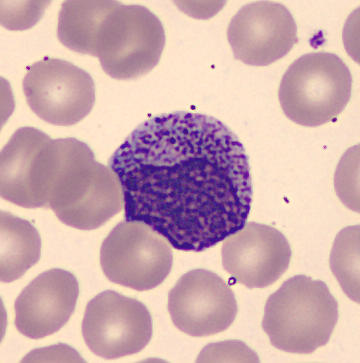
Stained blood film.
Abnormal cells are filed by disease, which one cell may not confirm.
Cell type: myelocyte.